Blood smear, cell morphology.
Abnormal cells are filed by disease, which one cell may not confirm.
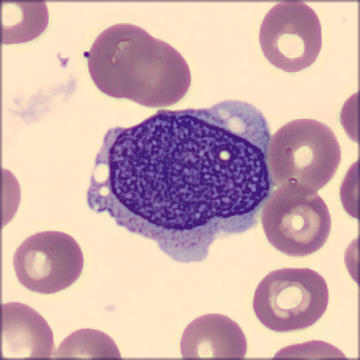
Classified as an acute promyelocytic leukemia (AML-M3) cell.